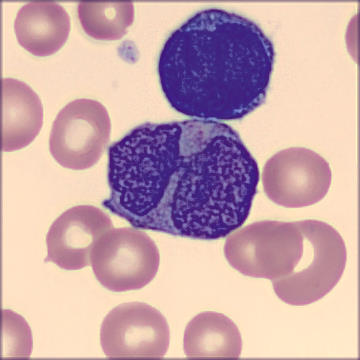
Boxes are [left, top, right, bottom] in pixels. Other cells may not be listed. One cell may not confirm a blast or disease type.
Stained blood film.
[103, 116, 261, 242]: acute promyelocytic leukemia (AML-M3) cell
[156, 5, 277, 122]: acute promyelocytic leukemia (AML-M3) cell